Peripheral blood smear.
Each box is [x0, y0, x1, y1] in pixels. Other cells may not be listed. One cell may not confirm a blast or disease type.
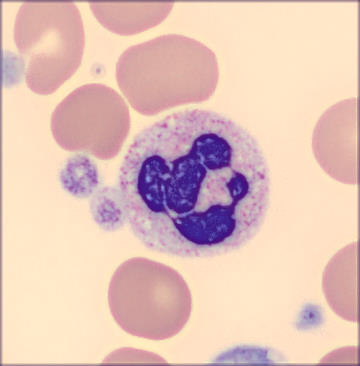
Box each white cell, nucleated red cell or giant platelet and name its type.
Neutrophil: [117, 106, 271, 260]